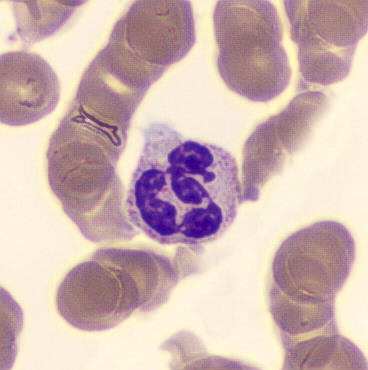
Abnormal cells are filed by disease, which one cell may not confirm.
Blood smear, cell morphology.
Neutrophil.